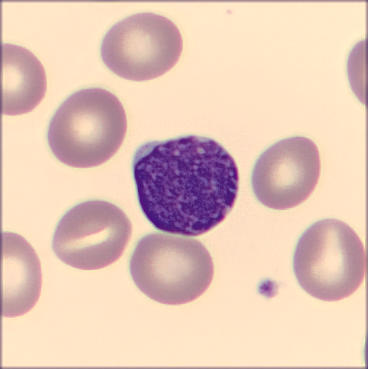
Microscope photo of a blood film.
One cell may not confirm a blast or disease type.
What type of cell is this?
Lymphoblast.